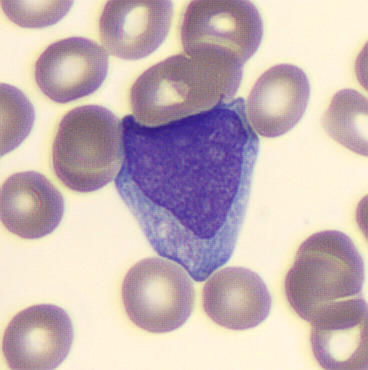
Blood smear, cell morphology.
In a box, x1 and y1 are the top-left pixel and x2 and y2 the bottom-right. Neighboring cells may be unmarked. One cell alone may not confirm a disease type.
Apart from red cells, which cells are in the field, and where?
Myeloblast: x1=110 y1=95 x2=265 y2=284